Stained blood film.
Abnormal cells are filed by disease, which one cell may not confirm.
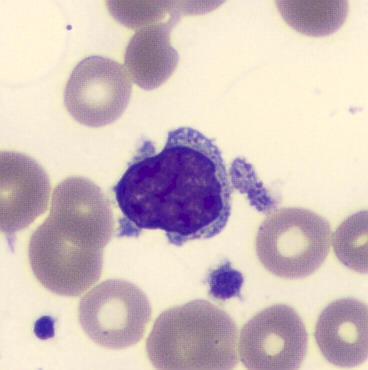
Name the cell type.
This is a lymphocyte.